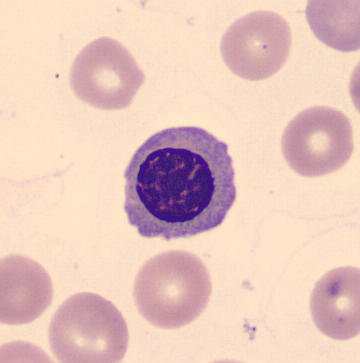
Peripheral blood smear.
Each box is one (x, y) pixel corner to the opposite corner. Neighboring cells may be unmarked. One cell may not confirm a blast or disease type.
Erythroblast: (123, 123) to (237, 243)